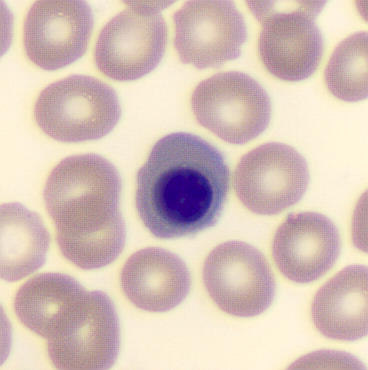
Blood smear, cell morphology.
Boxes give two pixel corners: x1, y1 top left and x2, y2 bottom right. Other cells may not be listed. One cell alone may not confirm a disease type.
Erythroblast: x1=133 y1=129 x2=231 y2=241